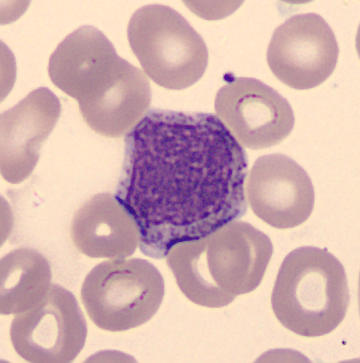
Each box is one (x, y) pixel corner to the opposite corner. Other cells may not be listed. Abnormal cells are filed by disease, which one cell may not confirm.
Microscope photo of a blood film.
Myelocyte: (114, 107) to (250, 258)